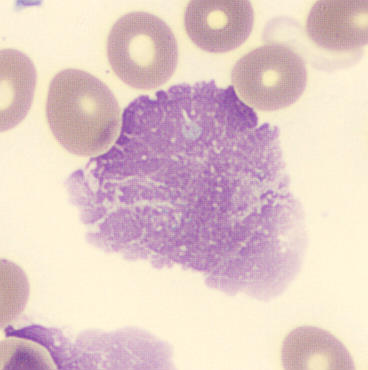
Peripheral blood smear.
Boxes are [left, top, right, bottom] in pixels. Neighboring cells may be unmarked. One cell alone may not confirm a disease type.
[69, 76, 303, 295]: lysed cell